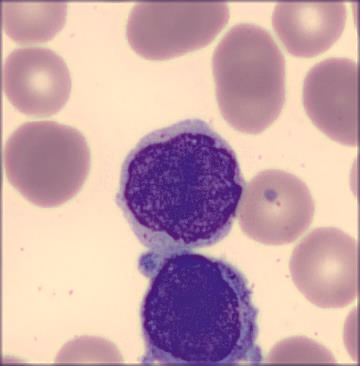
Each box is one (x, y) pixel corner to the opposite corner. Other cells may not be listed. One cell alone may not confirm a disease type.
Microscope photo of a blood film.
Acute promyelocytic leukemia (AML-M3) cell: (116, 118) to (246, 255)
Acute promyelocytic leukemia (AML-M3) cell: (137, 246) to (259, 365)